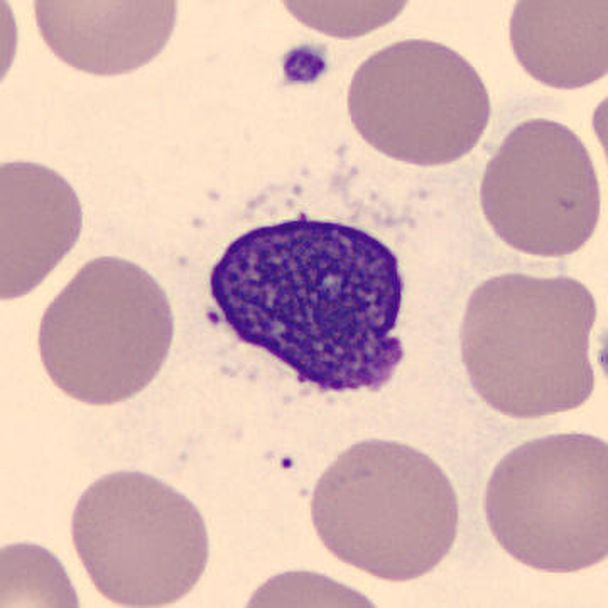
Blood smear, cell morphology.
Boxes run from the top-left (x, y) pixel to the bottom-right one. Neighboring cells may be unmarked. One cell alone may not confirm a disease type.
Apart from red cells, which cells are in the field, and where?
Lysed cell: (210, 215) to (407, 395)